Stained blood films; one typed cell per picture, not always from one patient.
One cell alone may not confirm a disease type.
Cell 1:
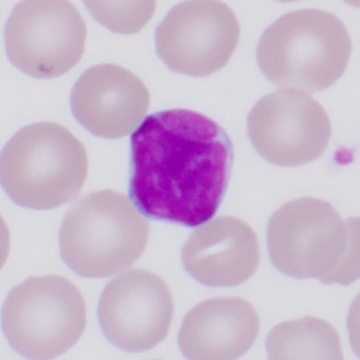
Follicular lymphoma cell.
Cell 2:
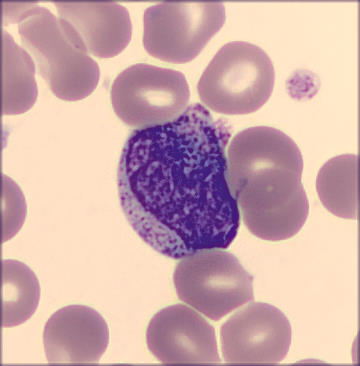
Metamyelocyte.
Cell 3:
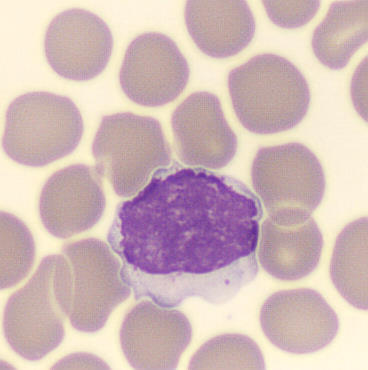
Large granular lymphocyte.
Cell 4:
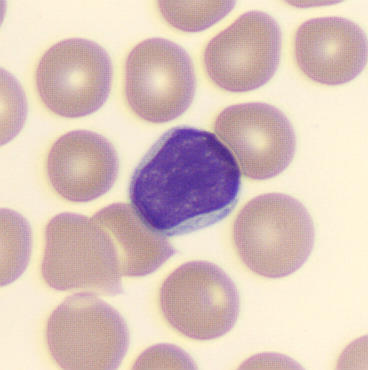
Chronic lymphocytic leukemia cell.
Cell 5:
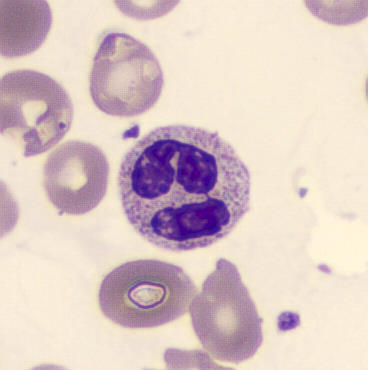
Neutrophil.
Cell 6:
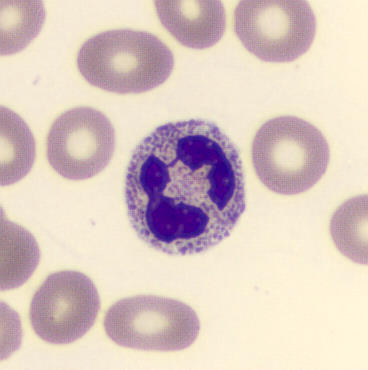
Neutrophil.